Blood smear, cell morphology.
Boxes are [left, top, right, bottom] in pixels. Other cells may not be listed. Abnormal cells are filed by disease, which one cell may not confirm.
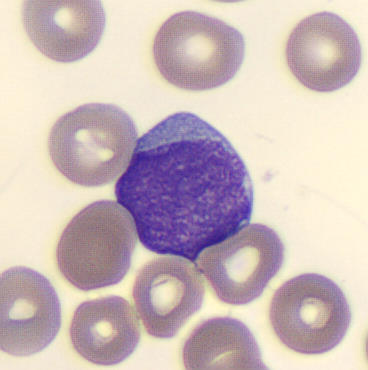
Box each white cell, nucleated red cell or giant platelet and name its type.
Myeloblast: [114, 111, 258, 263]